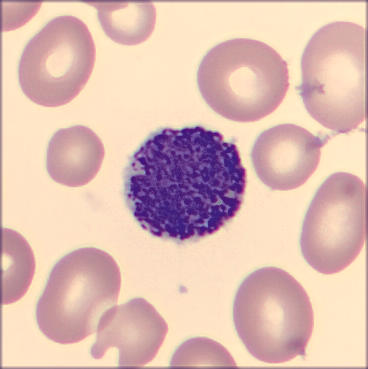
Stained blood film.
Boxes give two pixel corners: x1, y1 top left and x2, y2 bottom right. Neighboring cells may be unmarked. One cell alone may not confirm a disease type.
x1=122 y1=122 x2=247 y2=243: basophil